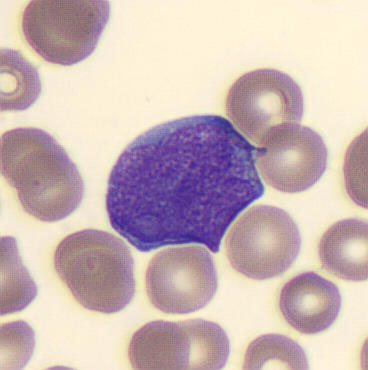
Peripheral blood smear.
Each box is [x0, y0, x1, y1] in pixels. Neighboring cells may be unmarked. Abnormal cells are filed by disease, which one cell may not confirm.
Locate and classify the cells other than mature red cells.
Myeloblast: [103, 107, 263, 257]